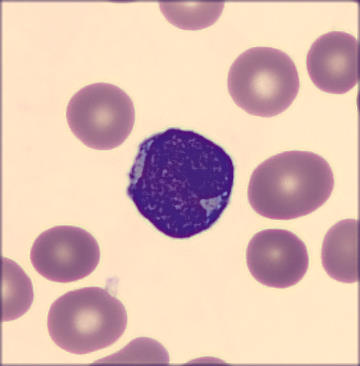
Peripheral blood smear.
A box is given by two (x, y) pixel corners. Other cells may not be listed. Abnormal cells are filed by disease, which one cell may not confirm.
Follicular lymphoma cell: (126, 125)-(236, 238)